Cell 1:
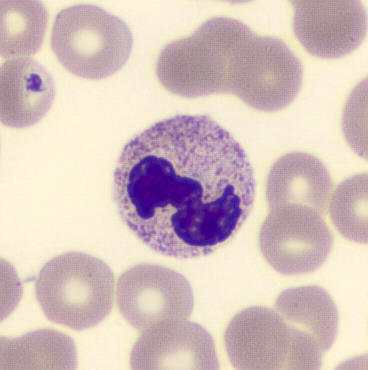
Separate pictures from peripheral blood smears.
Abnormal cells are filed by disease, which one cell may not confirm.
Neutrophil.
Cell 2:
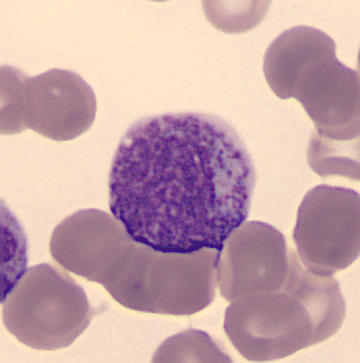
Myelocyte.